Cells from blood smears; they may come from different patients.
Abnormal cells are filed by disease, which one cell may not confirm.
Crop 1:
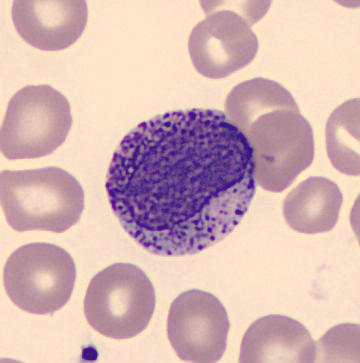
Myelocyte.
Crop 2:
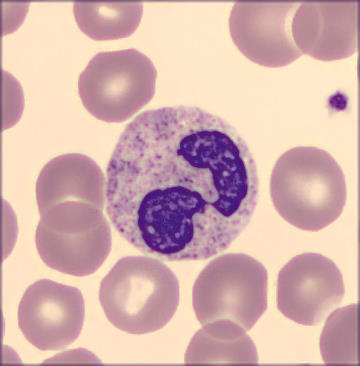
Neutrophil.
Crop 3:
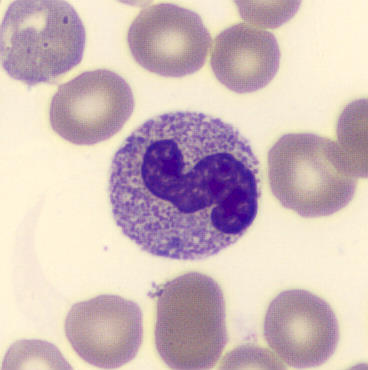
Neutrophil.